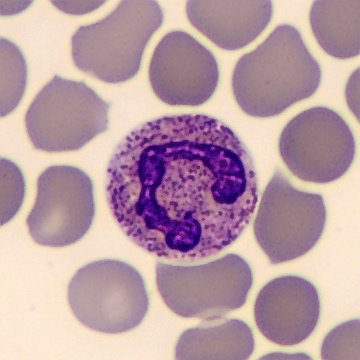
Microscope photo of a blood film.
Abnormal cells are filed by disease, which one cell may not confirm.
Cell type: neutrophil.